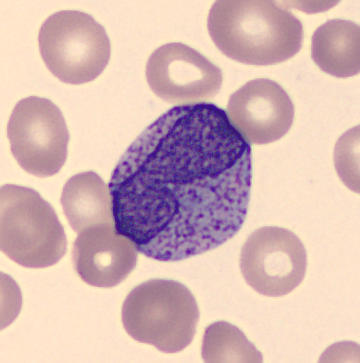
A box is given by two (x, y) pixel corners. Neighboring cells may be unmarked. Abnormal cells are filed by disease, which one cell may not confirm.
Microscope photo of a blood film.
(107, 101)-(254, 263): metamyelocyte